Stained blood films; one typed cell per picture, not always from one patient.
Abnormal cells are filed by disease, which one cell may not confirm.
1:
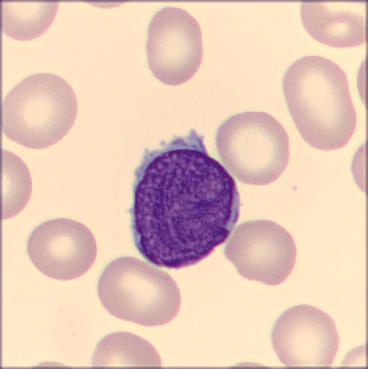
Sézary cell.
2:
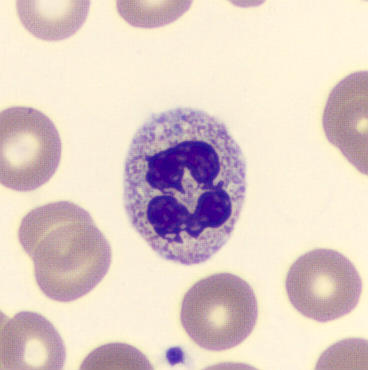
Neutrophil.
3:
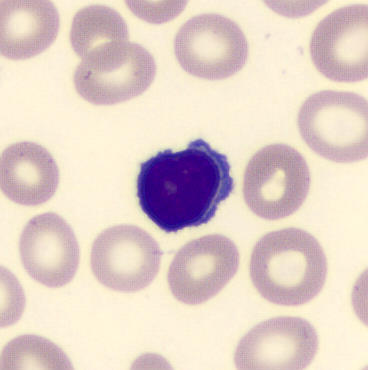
Lymphocyte.
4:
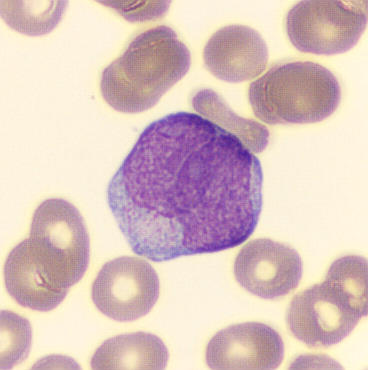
Acute promyelocytic leukemia (AML-M3) cell.